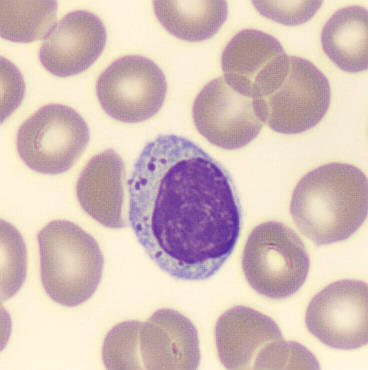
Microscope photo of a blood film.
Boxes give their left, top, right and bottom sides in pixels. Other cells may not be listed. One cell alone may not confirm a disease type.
left=126, top=133, right=244, bottom=283: large granular lymphocyte